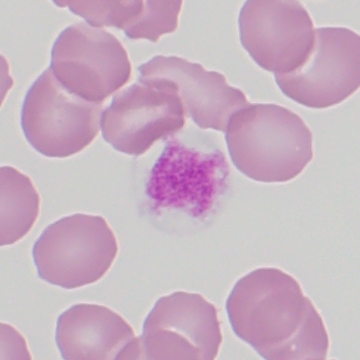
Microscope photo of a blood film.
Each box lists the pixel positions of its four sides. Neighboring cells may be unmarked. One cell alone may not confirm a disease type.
left=133, top=132, right=234, bottom=241: giant platelet